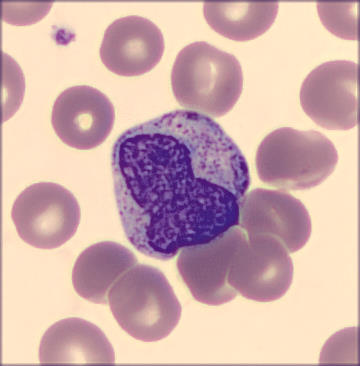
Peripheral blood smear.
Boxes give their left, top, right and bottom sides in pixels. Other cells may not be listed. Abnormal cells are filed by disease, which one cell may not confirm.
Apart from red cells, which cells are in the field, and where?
Metamyelocyte: left=109, top=106, right=248, bottom=260